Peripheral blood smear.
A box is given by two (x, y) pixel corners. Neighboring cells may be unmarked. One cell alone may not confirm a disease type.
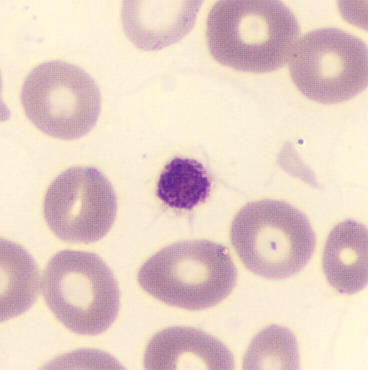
Giant platelet: (139, 145)-(212, 222)